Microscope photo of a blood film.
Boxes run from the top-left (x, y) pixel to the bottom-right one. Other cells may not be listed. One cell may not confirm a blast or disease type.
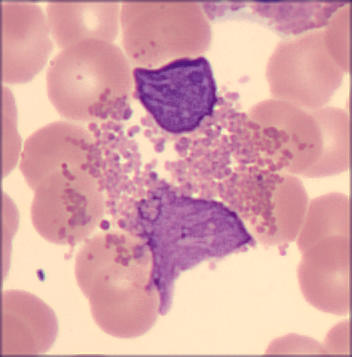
3 cells are marked: eosinophil (2) and lysed cell (1).
Eosinophil: (100, 56) to (267, 309)
Lysed cell: (133, 56) to (221, 134)
Eosinophil: (196, 0) to (352, 35)